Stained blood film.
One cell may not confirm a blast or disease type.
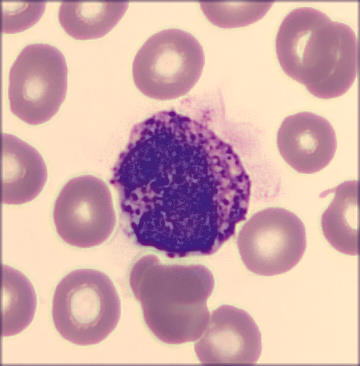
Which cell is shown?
This is a basophil.